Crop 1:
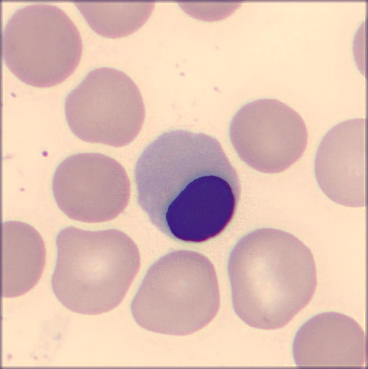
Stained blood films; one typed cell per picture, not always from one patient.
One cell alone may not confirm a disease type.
Erythroblast.
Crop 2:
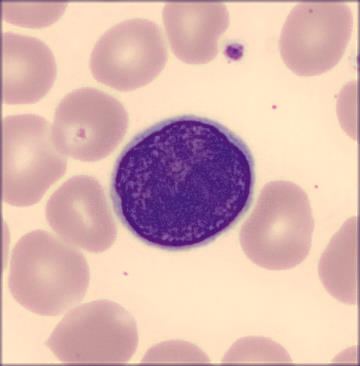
Sézary cell.
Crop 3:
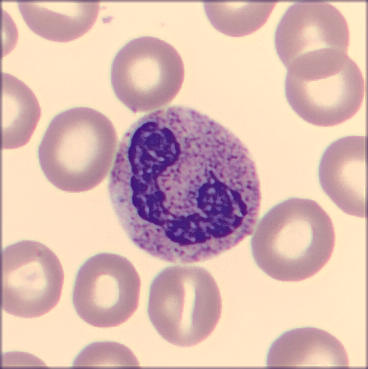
Neutrophil.
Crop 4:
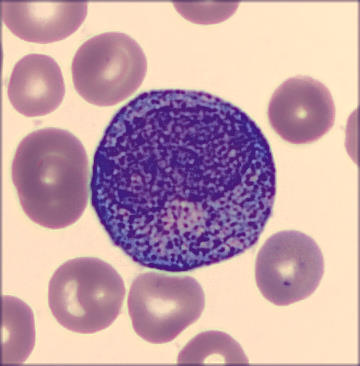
Promyelocyte.
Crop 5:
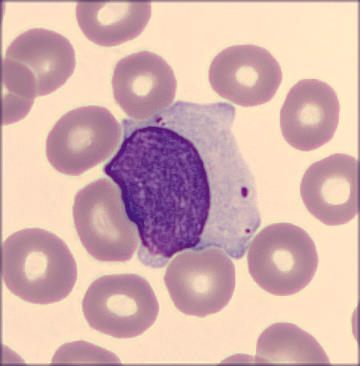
Large granular lymphocyte.
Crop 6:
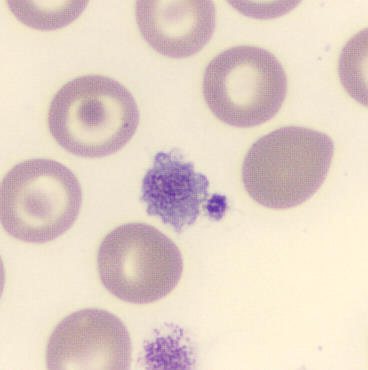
Giant platelet.